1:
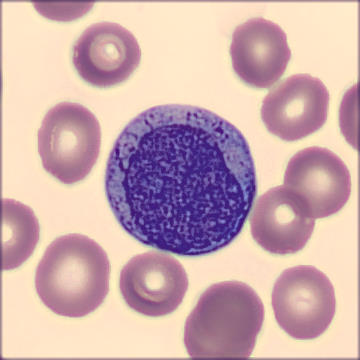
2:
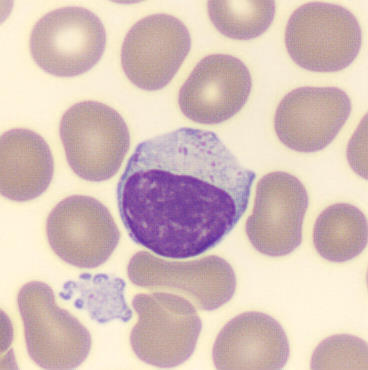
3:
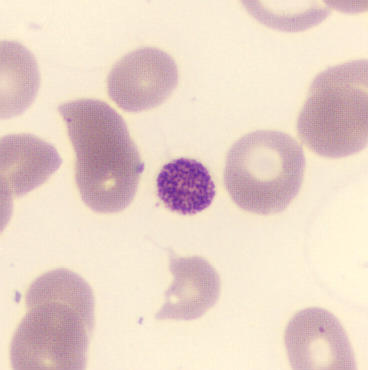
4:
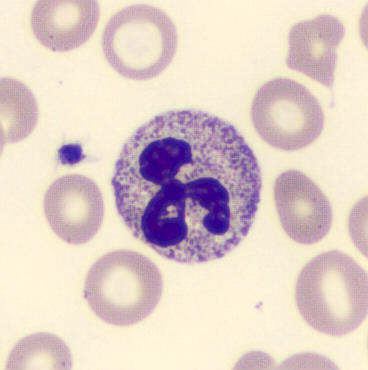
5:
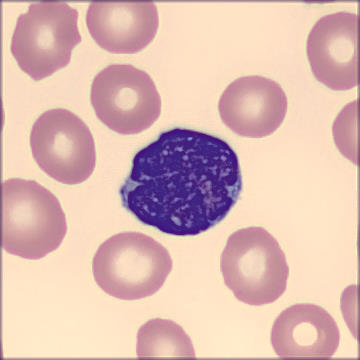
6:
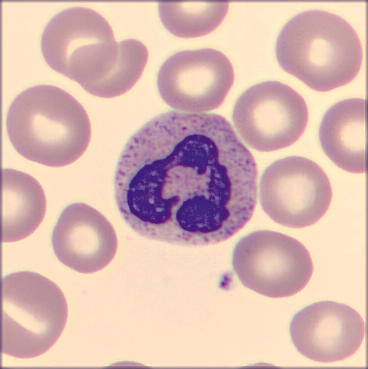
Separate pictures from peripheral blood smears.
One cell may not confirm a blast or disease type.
1: acute promyelocytic leukemia (AML-M3) cell
2: large granular lymphocyte
3: giant platelet
4: neutrophil
5: undifferentiated blast
6: neutrophil